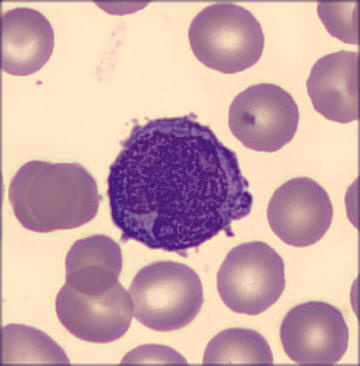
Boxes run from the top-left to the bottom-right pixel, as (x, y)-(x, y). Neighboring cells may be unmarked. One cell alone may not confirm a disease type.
Stained blood film.
Acute promyelocytic leukemia (AML-M3) cell: (103, 114)-(251, 256)